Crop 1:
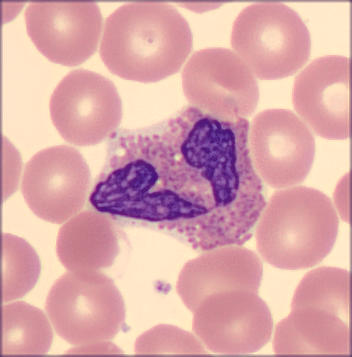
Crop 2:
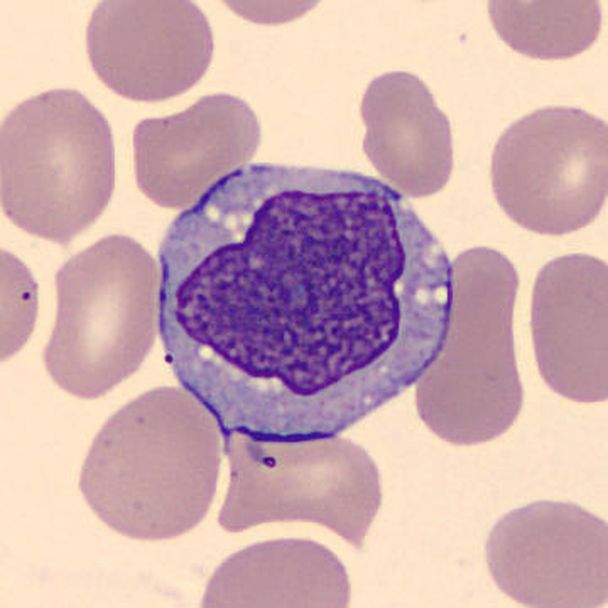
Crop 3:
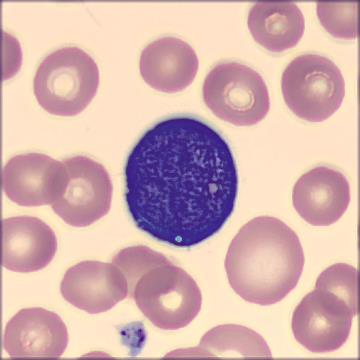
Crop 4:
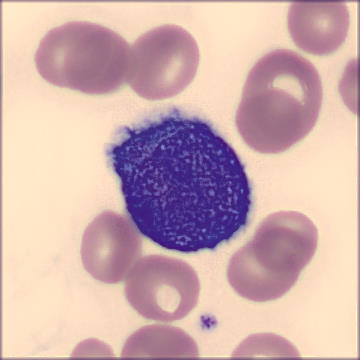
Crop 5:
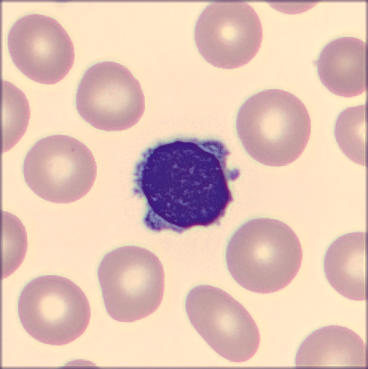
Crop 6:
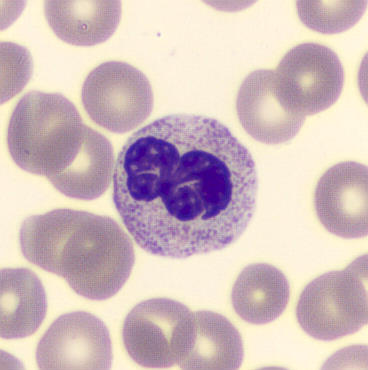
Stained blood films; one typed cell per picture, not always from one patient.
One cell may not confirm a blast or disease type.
Crop 1: eosinophil
Crop 2: monoblast
Crop 3: lymphoblast
Crop 4: acute promyelocytic leukemia (AML-M3) cell
Crop 5: chronic lymphocytic leukemia cell
Crop 6: neutrophil